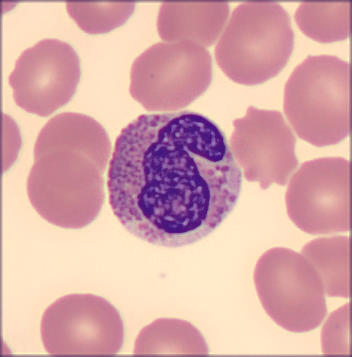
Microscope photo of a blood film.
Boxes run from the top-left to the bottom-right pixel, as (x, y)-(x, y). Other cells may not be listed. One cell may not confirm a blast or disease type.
Eosinophil: (105, 110)-(241, 251)